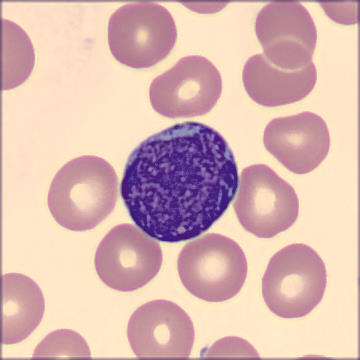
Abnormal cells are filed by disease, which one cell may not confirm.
Microscope photo of a blood film.
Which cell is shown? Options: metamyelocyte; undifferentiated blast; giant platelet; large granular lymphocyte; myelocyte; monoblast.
Undifferentiated blast.